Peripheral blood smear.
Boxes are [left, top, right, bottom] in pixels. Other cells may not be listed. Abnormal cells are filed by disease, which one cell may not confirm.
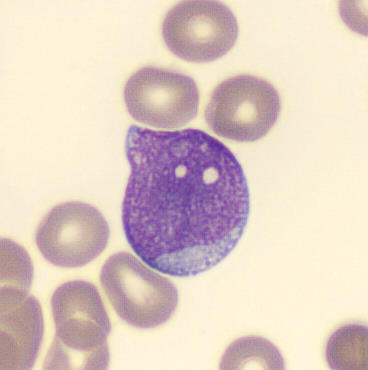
[116, 122, 254, 280]: undifferentiated blast